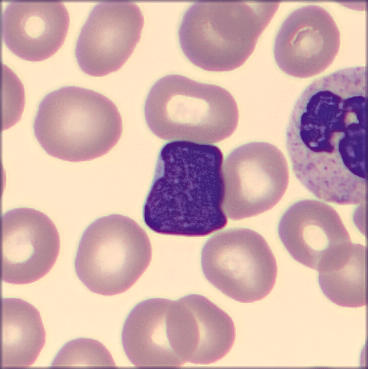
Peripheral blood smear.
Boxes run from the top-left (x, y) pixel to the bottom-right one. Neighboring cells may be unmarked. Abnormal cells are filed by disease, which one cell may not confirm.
(141, 138) to (227, 237): follicular lymphoma cell
(294, 51) to (355, 210): neutrophil